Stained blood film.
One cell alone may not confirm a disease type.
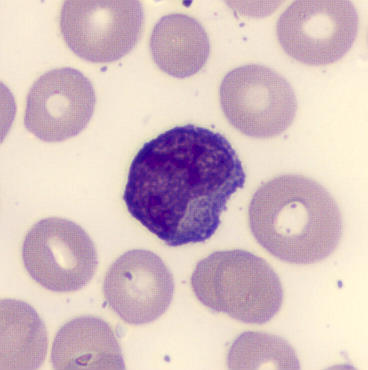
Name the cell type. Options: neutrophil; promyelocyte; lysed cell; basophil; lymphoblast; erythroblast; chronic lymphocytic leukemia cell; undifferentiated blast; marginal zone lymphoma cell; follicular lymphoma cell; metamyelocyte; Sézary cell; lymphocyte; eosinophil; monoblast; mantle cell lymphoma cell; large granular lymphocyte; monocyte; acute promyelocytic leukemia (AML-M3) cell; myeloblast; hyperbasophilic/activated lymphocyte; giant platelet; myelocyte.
Lymphoblast.